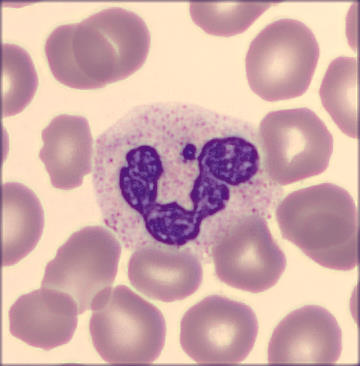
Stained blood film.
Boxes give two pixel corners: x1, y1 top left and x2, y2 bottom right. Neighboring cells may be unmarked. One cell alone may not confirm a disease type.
Neutrophil: x1=92 y1=98 x2=268 y2=262